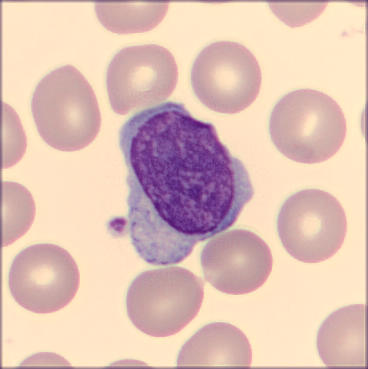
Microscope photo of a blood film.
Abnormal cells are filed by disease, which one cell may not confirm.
Chronic lymphocytic leukemia cell.